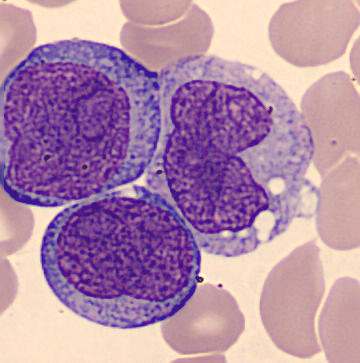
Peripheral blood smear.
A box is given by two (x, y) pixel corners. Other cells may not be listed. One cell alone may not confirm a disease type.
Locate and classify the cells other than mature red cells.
Monoblast: (1, 38)-(158, 203)
Monoblast: (41, 194)-(198, 330)
Monoblast: (162, 51)-(311, 200)
3 cells are marked: monoblast (3).